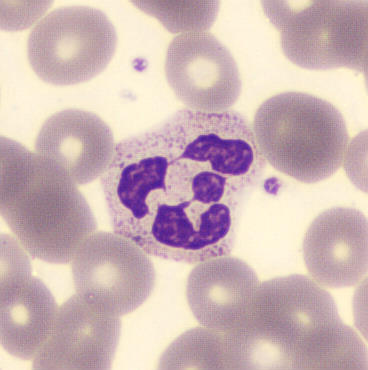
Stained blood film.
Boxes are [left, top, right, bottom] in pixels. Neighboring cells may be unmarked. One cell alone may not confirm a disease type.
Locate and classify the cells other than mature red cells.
Neutrophil: [101, 108, 261, 265]